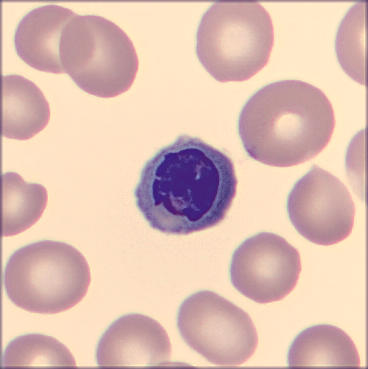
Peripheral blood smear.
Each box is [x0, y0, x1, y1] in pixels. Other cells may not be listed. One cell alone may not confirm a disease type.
[134, 133, 237, 237]: erythroblast